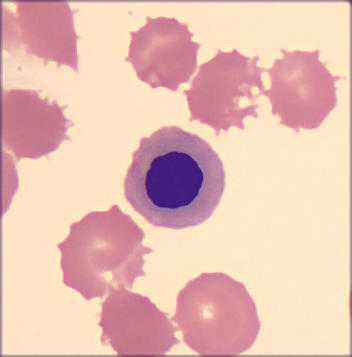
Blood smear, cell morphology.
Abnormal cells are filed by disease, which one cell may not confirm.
The cell is an erythroblast.